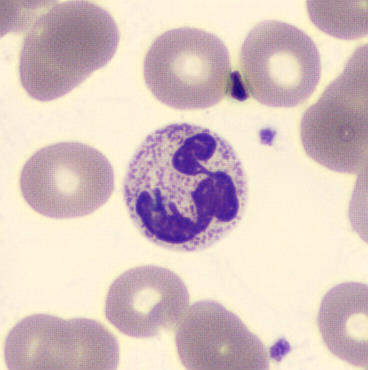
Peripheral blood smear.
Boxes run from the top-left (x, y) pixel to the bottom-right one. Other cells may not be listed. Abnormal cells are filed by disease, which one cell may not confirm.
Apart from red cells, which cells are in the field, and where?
Neutrophil: (122, 119) to (250, 256)